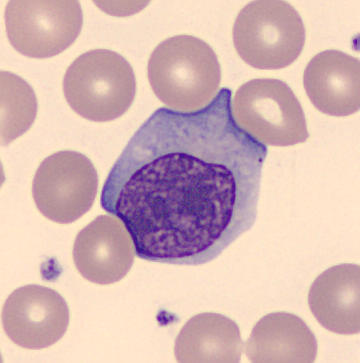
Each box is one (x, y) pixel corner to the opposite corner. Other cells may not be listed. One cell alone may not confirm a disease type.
Peripheral blood smear.
(99, 90) to (268, 270): hyperbasophilic/activated lymphocyte